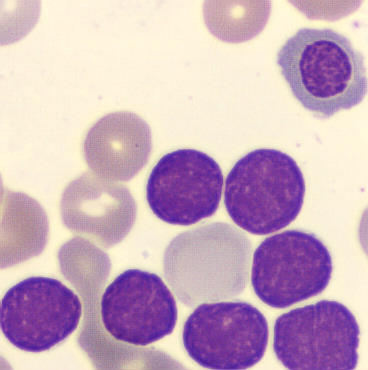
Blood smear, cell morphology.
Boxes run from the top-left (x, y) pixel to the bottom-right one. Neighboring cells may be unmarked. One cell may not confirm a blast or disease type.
Follicular lymphoma cell: (0, 274) to (84, 353)
Follicular lymphoma cell: (80, 267) to (179, 366)
Follicular lymphoma cell: (145, 146) to (223, 224)
Follicular lymphoma cell: (179, 300) to (270, 368)
Follicular lymphoma cell: (223, 145) to (306, 235)
Follicular lymphoma cell: (245, 216) to (327, 298)
Erythroblast: (267, 1) to (364, 117)
7 cells are marked: follicular lymphoma cell (6) and erythroblast (1).